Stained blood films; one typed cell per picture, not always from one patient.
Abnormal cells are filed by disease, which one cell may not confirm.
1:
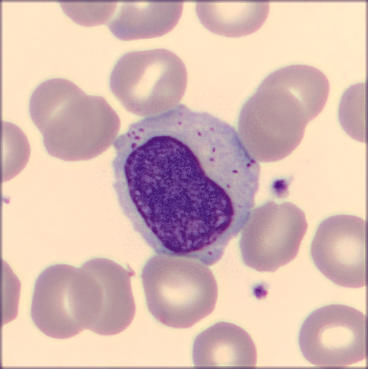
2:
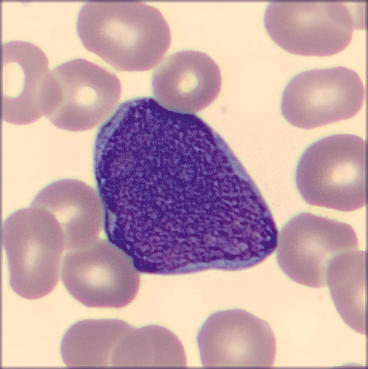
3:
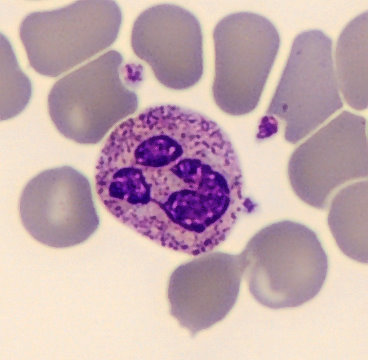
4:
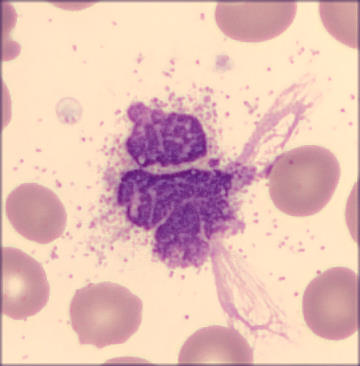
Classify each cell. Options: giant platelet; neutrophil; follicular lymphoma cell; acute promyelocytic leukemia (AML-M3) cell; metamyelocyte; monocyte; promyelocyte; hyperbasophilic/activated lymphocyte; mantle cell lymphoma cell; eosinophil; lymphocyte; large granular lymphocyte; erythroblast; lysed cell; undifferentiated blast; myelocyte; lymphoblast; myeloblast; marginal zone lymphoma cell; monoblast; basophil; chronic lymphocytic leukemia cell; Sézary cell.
1: large granular lymphocyte
2: myeloblast
3: neutrophil
4: lysed cell